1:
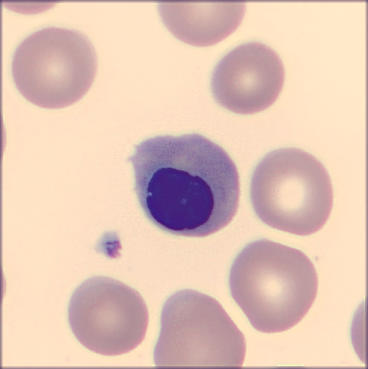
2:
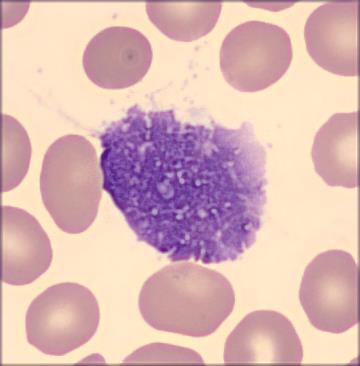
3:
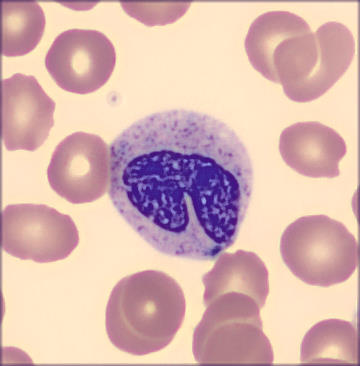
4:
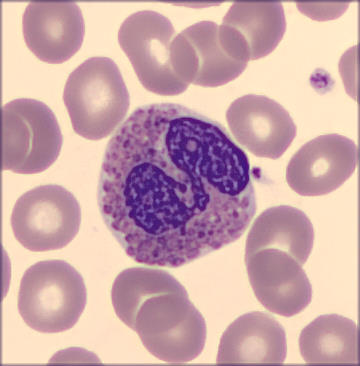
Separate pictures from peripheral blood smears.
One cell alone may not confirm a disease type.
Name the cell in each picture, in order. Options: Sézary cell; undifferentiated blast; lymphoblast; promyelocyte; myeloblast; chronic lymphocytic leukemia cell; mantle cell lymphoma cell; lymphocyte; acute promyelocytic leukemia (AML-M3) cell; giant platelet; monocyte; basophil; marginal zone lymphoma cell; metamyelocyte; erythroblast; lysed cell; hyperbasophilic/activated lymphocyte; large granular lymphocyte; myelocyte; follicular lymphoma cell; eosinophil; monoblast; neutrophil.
1: erythroblast
2: lysed cell
3: neutrophil
4: eosinophil